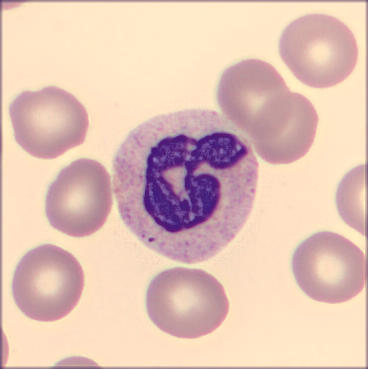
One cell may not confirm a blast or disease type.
Microscope photo of a blood film.
Neutrophil.